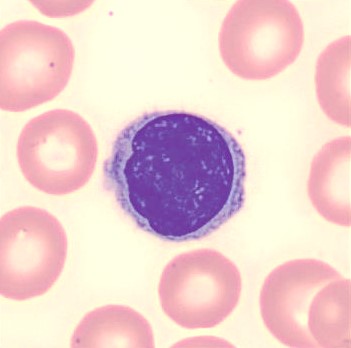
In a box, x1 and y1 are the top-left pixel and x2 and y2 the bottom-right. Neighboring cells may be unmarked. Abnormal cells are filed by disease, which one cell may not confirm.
Peripheral blood smear.
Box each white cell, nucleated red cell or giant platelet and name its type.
Lymphocyte: x1=100 y1=106 x2=249 y2=245